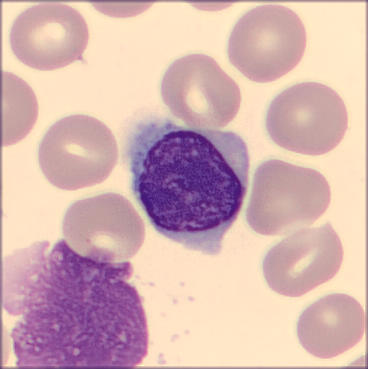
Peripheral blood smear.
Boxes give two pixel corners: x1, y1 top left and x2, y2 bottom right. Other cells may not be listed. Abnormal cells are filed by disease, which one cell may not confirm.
Lysed cell: x1=6 y1=222 x2=146 y2=369
Chronic lymphocytic leukemia cell: x1=125 y1=115 x2=250 y2=254